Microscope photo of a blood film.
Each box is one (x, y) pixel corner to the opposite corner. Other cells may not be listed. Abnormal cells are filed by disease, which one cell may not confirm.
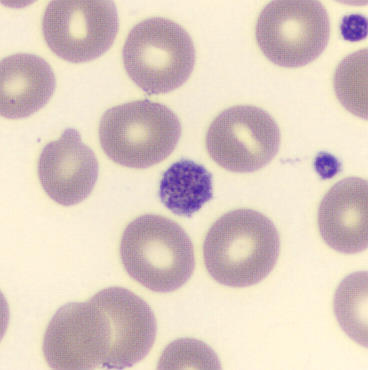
(158, 149) to (216, 221): giant platelet